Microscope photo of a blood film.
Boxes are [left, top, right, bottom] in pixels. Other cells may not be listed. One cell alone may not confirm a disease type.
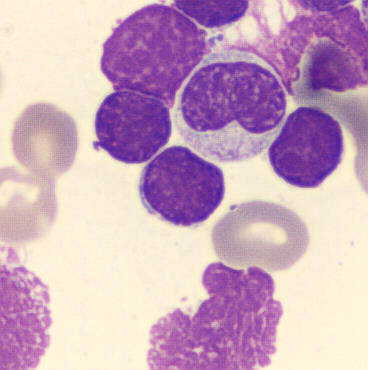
5 cells are marked: lysed cell (2), follicular lymphoma cell (2) and metamyelocyte (1).
Lysed cell: [110, 5, 204, 92]
Follicular lymphoma cell: [128, 140, 225, 245]
Lysed cell: [141, 270, 269, 370]
Metamyelocyte: [178, 56, 280, 148]
Follicular lymphoma cell: [270, 89, 350, 225]